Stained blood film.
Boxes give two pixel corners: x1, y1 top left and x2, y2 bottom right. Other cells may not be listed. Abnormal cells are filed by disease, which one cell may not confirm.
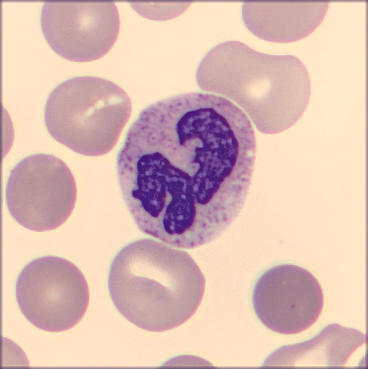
Neutrophil: x1=116 y1=90 x2=258 y2=251